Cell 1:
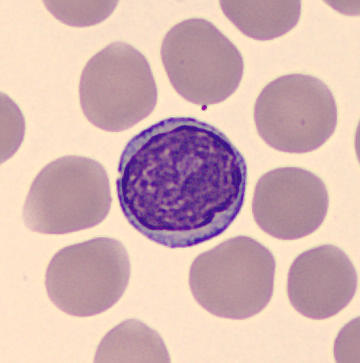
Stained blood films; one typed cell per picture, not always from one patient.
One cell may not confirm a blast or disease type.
Chronic lymphocytic leukemia cell.
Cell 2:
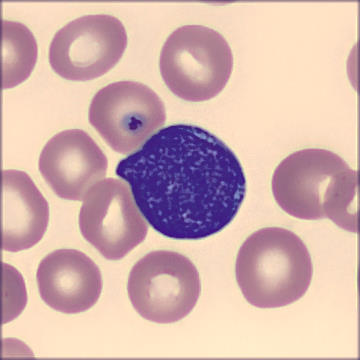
Undifferentiated blast.
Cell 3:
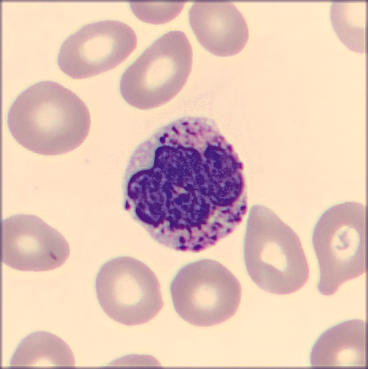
Basophil.
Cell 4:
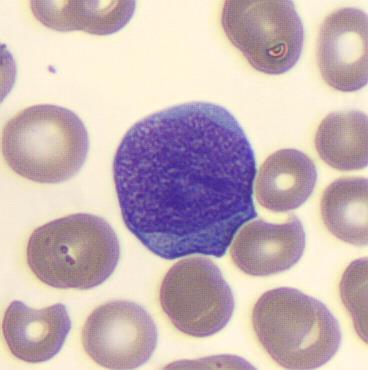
Myeloblast.
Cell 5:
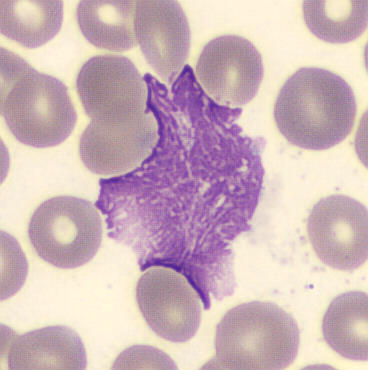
Lysed cell.
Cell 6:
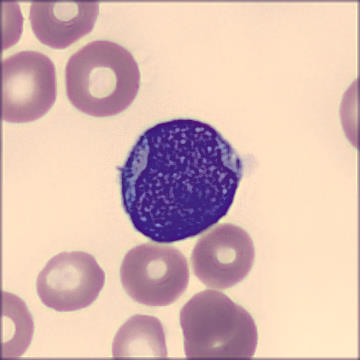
Undifferentiated blast.